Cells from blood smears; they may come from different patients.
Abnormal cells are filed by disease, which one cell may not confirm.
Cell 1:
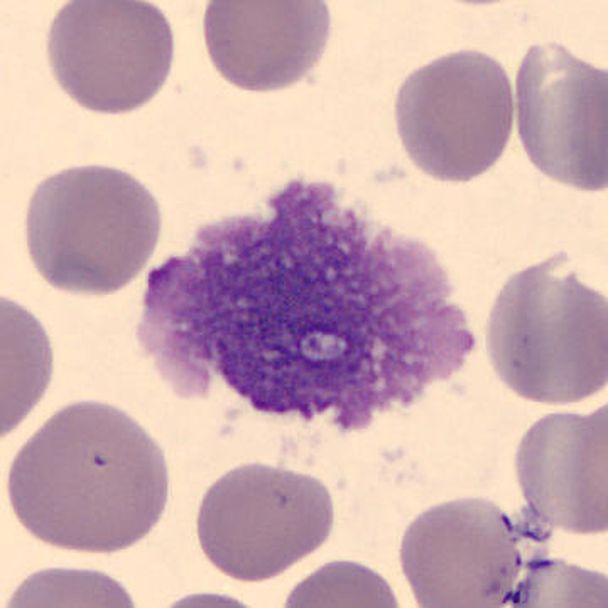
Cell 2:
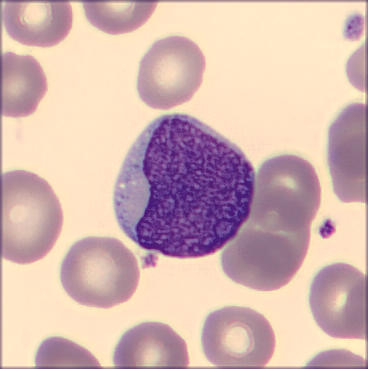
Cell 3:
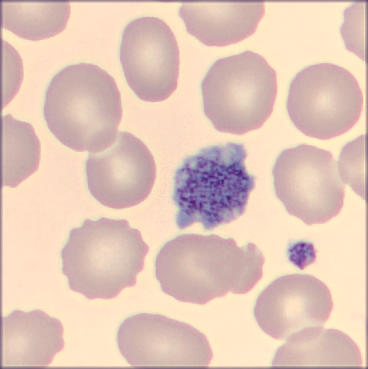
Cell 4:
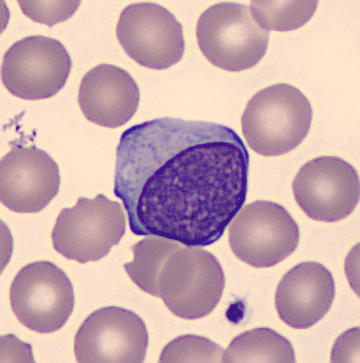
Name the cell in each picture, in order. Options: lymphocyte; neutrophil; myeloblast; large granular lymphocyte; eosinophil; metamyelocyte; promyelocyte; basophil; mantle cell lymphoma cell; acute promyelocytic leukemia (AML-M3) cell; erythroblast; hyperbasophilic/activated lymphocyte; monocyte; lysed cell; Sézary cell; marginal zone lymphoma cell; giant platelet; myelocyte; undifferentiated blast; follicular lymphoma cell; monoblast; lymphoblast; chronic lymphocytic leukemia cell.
Cell 1: lysed cell
Cell 2: myeloblast
Cell 3: giant platelet
Cell 4: hyperbasophilic/activated lymphocyte